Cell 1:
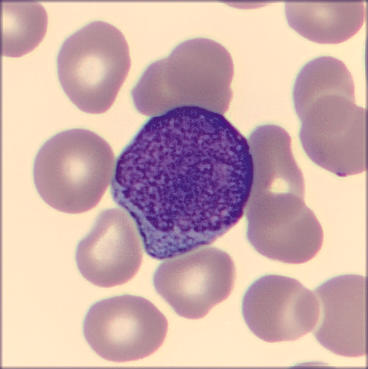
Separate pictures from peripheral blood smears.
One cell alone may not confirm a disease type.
Myeloblast.
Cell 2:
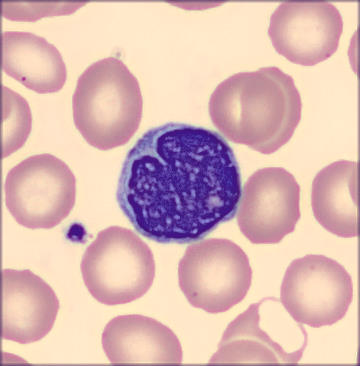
Follicular lymphoma cell.